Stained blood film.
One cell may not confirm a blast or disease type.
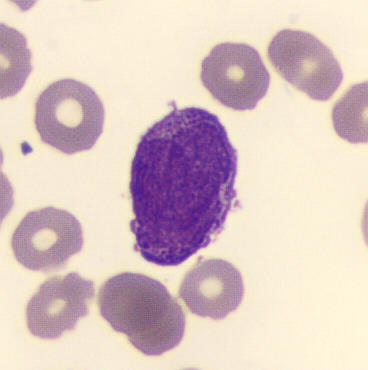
Acute promyelocytic leukemia (AML-M3) cell.